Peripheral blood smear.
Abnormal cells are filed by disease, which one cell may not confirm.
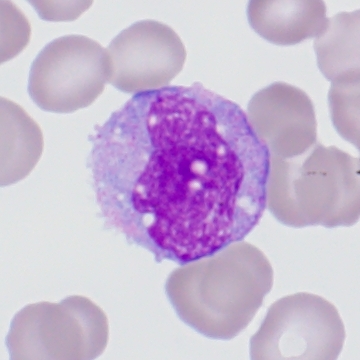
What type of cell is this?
Monocyte.